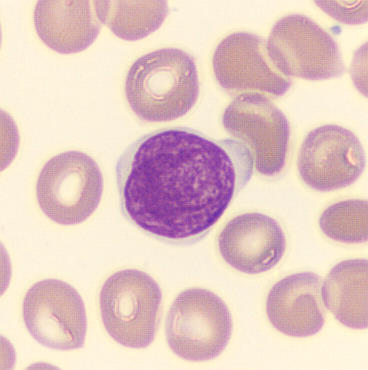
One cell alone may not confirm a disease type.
Microscope photo of a blood film.
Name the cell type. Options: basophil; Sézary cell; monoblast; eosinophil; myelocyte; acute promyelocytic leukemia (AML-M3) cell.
Sézary cell.